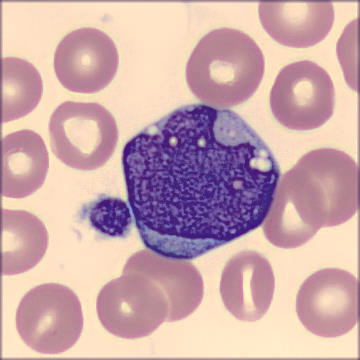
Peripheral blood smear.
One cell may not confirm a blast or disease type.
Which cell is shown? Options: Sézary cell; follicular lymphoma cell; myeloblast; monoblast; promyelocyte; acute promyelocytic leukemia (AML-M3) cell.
The cell is a myeloblast.